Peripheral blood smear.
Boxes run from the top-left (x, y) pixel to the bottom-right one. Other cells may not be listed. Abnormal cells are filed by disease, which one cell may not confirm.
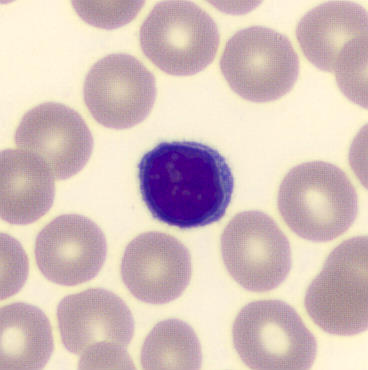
(136, 135) to (238, 229): lymphocyte